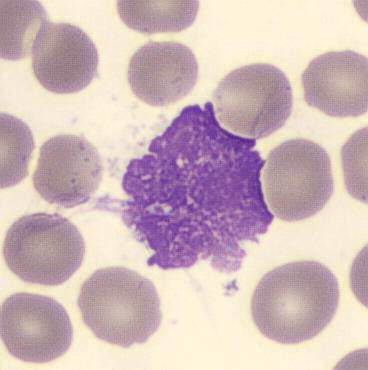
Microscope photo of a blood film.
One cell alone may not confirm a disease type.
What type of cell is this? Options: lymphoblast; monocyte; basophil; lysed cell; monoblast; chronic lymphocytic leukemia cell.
Lysed cell.